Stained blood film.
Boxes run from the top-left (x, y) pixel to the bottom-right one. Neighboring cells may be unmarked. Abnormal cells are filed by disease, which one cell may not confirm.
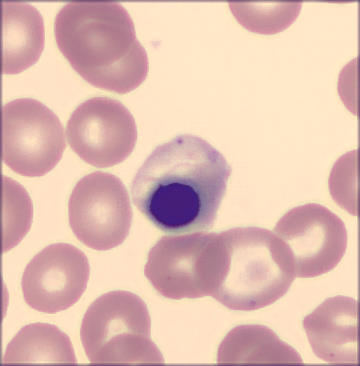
(132, 133) to (229, 231): erythroblast